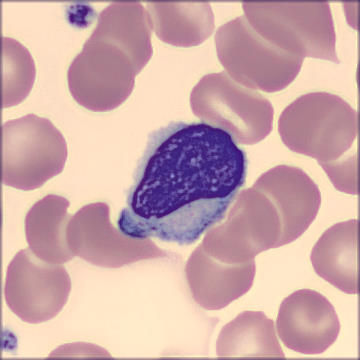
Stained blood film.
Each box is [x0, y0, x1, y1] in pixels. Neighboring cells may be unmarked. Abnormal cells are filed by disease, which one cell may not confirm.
[122, 118, 247, 246]: large granular lymphocyte